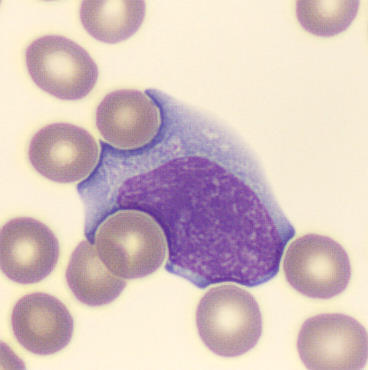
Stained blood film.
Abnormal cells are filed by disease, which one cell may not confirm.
This is a hyperbasophilic/activated lymphocyte.